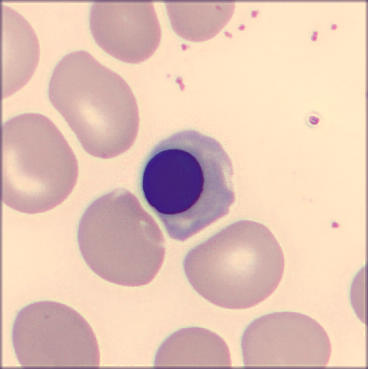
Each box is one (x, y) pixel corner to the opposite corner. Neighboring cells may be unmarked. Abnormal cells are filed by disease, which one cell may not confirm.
Stained blood film.
(140, 127) to (234, 241): erythroblast